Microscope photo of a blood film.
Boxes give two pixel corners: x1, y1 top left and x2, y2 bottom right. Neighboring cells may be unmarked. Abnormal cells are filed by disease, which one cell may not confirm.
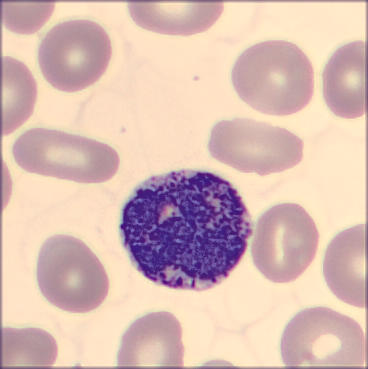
Basophil: x1=116 y1=165 x2=252 y2=294